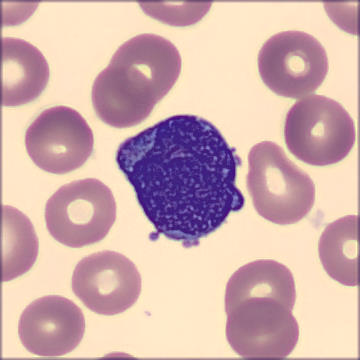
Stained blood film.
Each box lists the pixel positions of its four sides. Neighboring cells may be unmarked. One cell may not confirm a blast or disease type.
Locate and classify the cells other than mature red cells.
Acute promyelocytic leukemia (AML-M3) cell: left=115, top=113, right=244, bottom=249